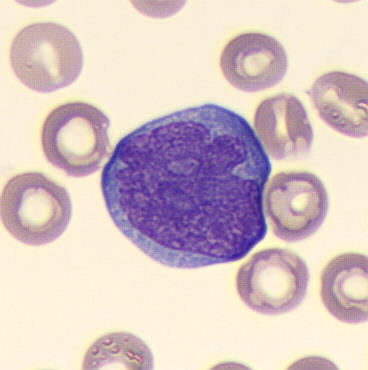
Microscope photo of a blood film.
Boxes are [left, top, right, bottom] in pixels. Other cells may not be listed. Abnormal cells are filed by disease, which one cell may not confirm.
Acute promyelocytic leukemia (AML-M3) cell: [98, 100, 275, 273]